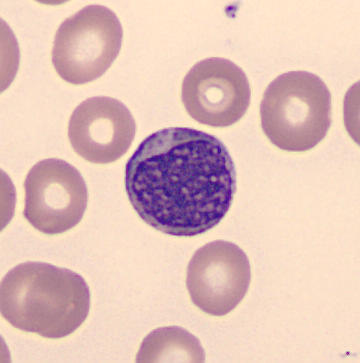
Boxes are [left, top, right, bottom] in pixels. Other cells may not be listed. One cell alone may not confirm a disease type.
Peripheral blood smear.
Myelocyte: [124, 125, 238, 236]